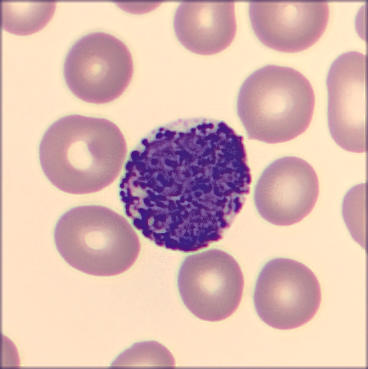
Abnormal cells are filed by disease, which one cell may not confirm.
Peripheral blood smear.
Classified as a basophil.